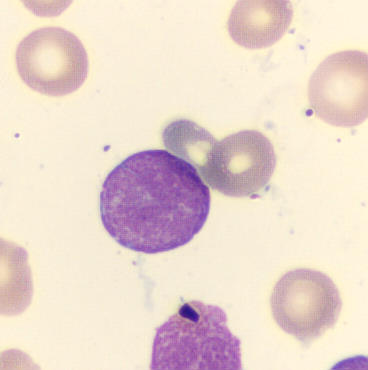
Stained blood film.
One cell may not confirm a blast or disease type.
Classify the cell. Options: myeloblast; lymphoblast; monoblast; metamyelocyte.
Lymphoblast.